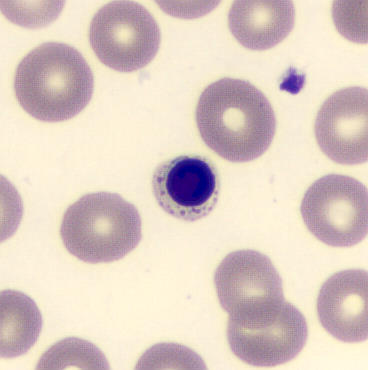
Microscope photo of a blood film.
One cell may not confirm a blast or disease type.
The cell is an erythroblast.